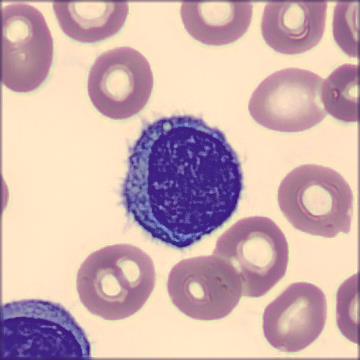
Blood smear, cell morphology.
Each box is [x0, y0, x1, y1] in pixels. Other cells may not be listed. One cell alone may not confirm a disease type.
[118, 111, 246, 250]: mantle cell lymphoma cell